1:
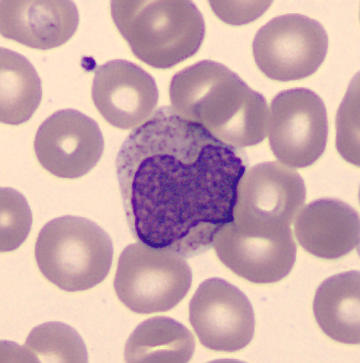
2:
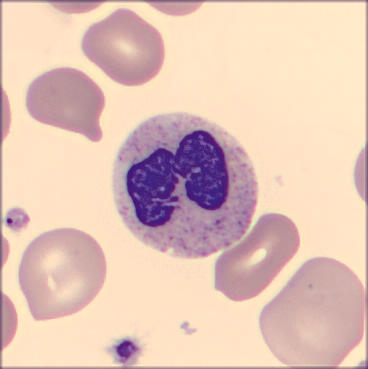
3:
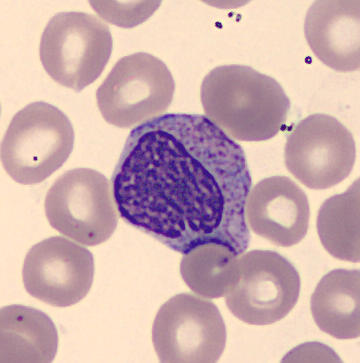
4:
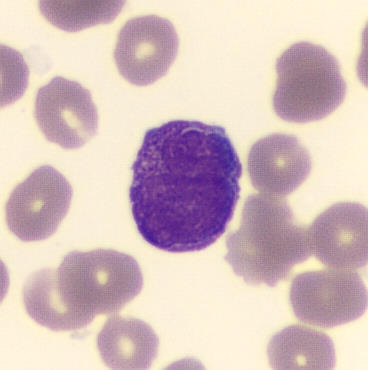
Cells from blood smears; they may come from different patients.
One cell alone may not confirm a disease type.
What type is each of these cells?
1: metamyelocyte
2: neutrophil
3: myelocyte
4: acute promyelocytic leukemia (AML-M3) cell